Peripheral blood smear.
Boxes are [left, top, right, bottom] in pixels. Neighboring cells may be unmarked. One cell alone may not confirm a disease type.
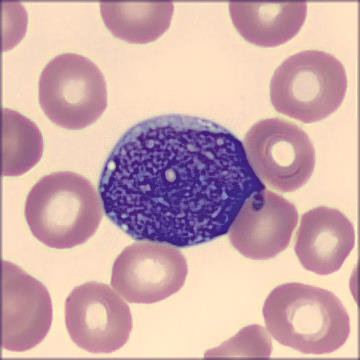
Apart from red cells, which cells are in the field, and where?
Undifferentiated blast: [94, 111, 262, 251]